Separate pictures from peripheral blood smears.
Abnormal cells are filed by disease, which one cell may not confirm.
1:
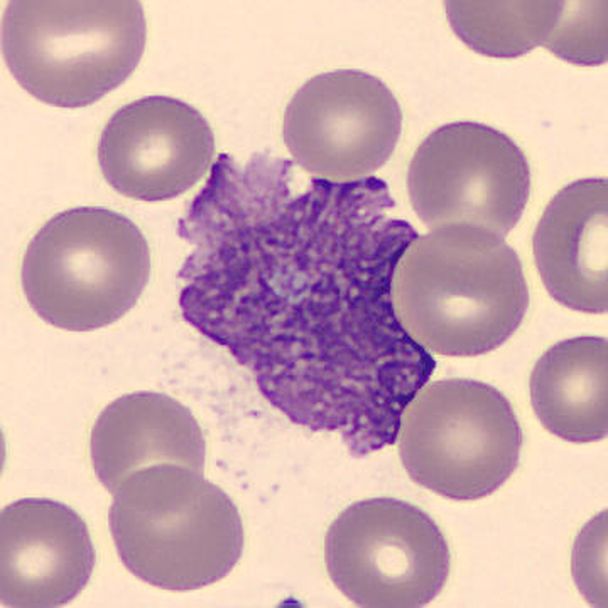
Lysed cell.
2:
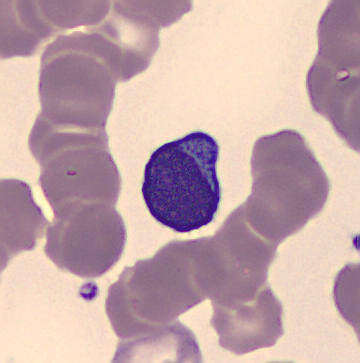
Lymphocyte.
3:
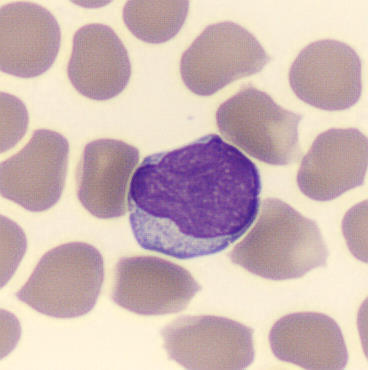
Hyperbasophilic/activated lymphocyte.
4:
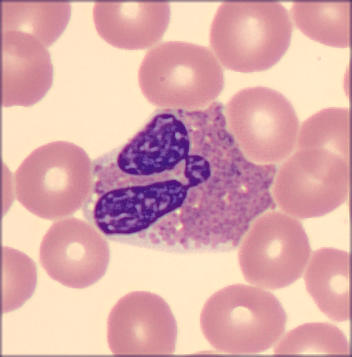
Eosinophil.